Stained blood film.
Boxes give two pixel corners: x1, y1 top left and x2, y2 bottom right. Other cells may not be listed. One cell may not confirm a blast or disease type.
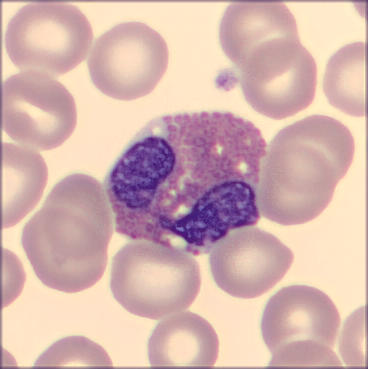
Eosinophil: x1=104 y1=106 x2=267 y2=258